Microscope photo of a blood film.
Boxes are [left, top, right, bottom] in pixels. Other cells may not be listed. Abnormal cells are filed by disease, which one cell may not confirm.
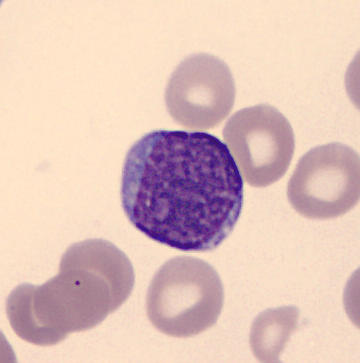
Lymphoblast: [118, 127, 245, 254]